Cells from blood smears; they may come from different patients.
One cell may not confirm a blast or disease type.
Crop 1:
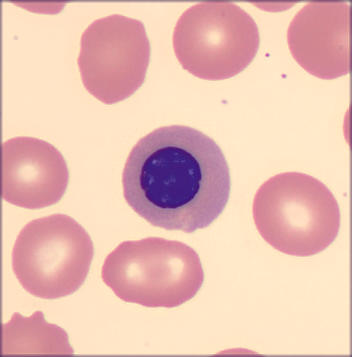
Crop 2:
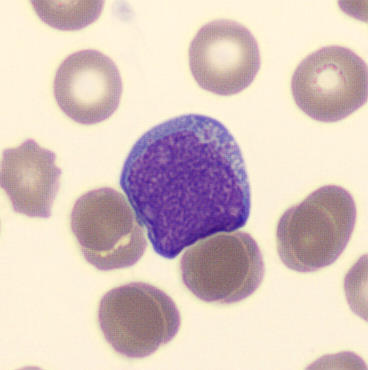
Crop 1: erythroblast
Crop 2: myeloblast